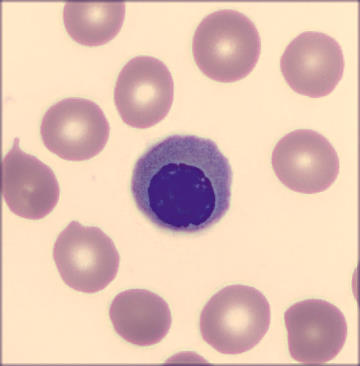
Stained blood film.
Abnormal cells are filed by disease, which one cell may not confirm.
Erythroblast.